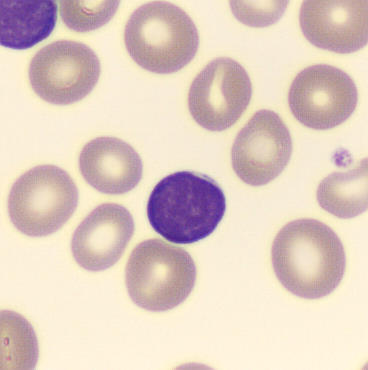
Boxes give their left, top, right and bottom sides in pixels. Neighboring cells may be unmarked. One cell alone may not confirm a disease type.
Stained blood film.
Follicular lymphoma cell: left=143, top=166, right=229, bottom=244